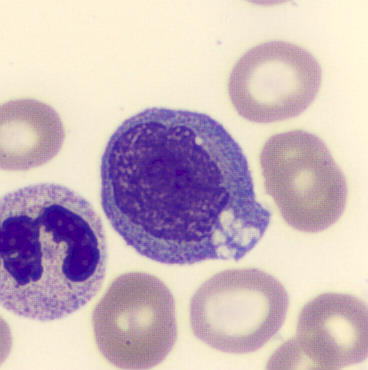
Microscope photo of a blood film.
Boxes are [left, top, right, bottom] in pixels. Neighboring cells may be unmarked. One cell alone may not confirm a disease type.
Monocyte: [95, 104, 268, 269]